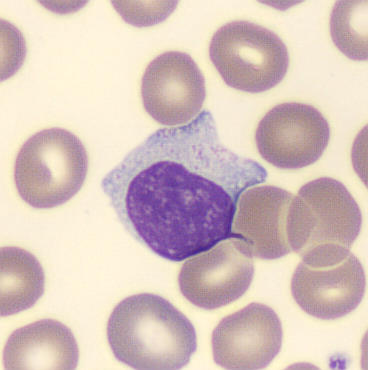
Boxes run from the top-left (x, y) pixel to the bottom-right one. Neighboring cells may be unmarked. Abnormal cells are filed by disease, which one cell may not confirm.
Microscope photo of a blood film.
Large granular lymphocyte: (100, 113) to (250, 264)